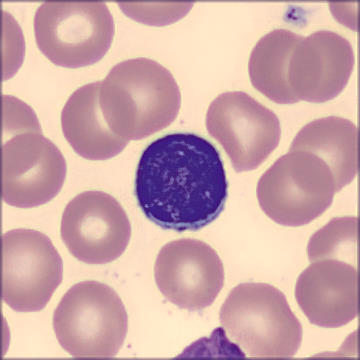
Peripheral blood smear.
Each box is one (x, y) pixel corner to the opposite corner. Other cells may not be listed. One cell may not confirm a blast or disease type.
Chronic lymphocytic leukemia cell: (132, 131) to (229, 233)
Chronic lymphocytic leukemia cell: (153, 328) to (265, 360)